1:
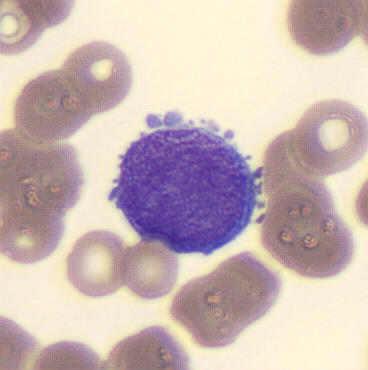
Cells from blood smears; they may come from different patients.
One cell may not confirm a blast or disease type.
Undifferentiated blast.
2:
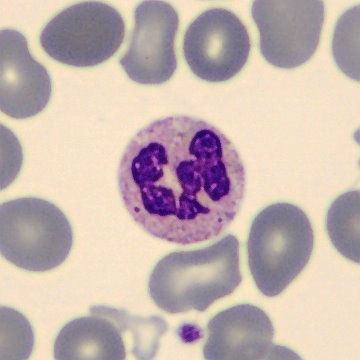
Neutrophil.